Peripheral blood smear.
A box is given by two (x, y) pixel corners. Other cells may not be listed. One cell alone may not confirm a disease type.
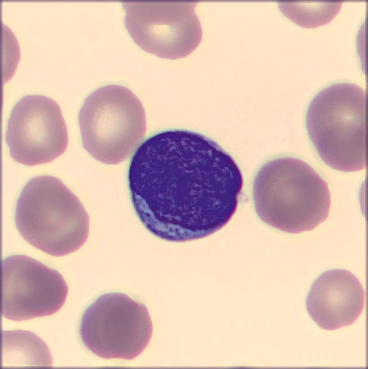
Lymphoblast: (126, 127)-(242, 243)